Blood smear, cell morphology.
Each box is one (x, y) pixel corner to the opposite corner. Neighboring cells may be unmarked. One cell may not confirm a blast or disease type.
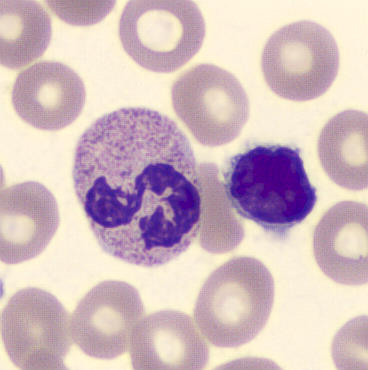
Neutrophil: (71, 105) to (206, 269)
Lymphocyte: (224, 138) to (316, 239)